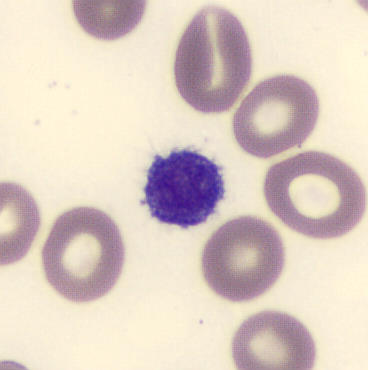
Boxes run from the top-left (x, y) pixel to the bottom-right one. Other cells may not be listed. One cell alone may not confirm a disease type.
Microscope photo of a blood film.
(139, 145) to (227, 228): giant platelet